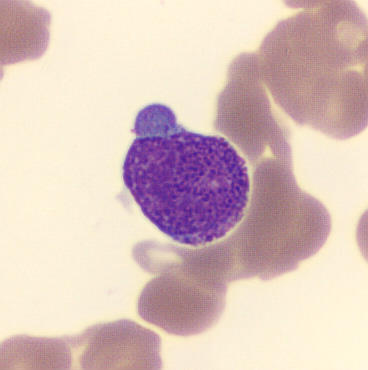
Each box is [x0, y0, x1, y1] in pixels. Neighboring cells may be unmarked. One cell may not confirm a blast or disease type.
Stained blood film.
Acute promyelocytic leukemia (AML-M3) cell: [119, 105, 251, 246]